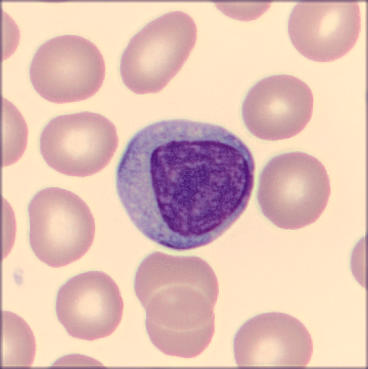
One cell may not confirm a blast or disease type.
Microscope photo of a blood film.
Lymphocyte.